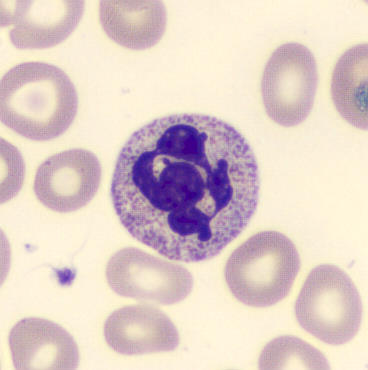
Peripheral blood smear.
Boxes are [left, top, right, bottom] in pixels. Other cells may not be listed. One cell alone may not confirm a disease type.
[108, 108, 263, 264]: neutrophil